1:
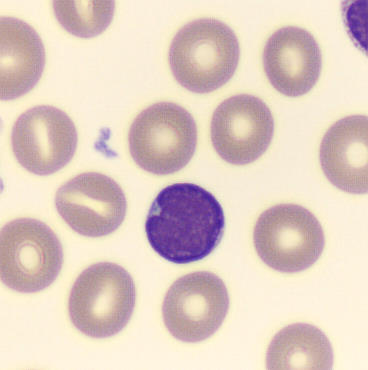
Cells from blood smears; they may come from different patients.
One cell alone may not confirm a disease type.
Follicular lymphoma cell.
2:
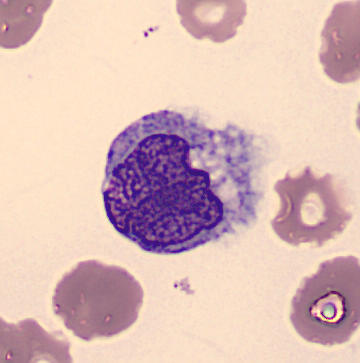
Monoblast.